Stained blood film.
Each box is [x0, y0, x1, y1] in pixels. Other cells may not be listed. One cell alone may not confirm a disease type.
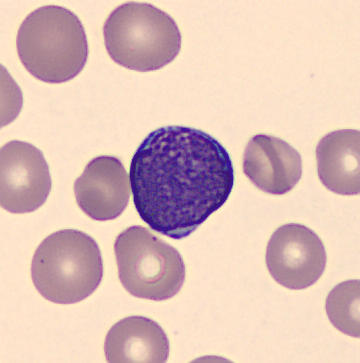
[127, 121, 235, 239]: lymphoblast